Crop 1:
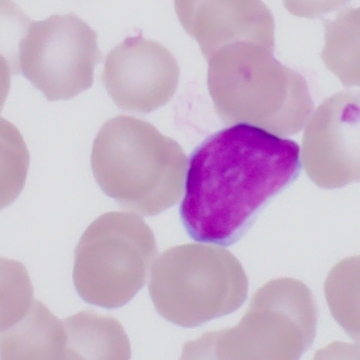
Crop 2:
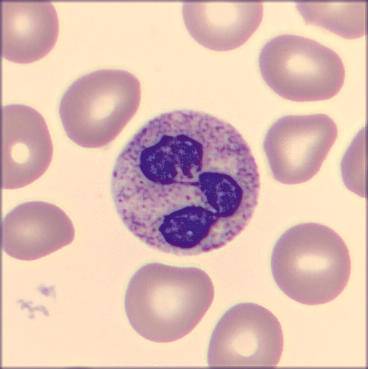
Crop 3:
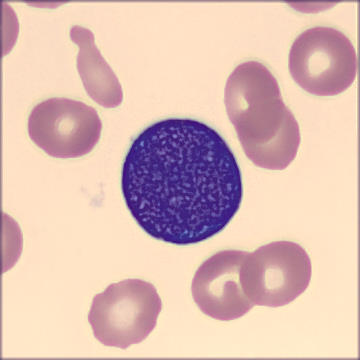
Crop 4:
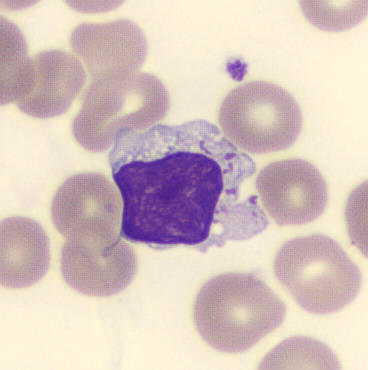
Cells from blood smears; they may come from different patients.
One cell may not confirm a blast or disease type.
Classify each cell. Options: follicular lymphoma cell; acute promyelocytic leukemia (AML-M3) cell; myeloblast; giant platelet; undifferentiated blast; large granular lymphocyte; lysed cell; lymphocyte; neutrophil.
Crop 1: follicular lymphoma cell
Crop 2: neutrophil
Crop 3: acute promyelocytic leukemia (AML-M3) cell
Crop 4: large granular lymphocyte